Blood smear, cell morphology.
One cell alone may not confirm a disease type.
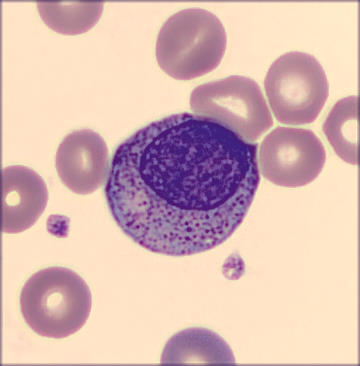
Myelocyte.